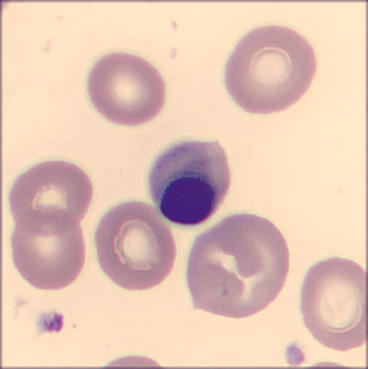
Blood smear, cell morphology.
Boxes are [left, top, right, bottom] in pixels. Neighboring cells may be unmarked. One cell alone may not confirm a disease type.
Erythroblast: [146, 140, 232, 225]